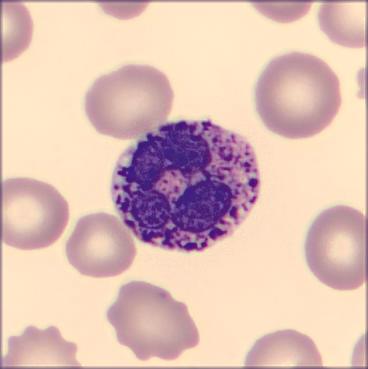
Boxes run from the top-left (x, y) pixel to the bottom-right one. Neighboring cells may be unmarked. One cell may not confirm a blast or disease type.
Stained blood film.
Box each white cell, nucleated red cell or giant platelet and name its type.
Basophil: (108, 116) to (260, 255)